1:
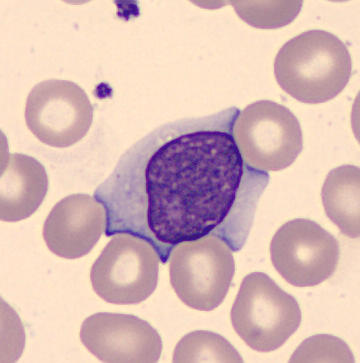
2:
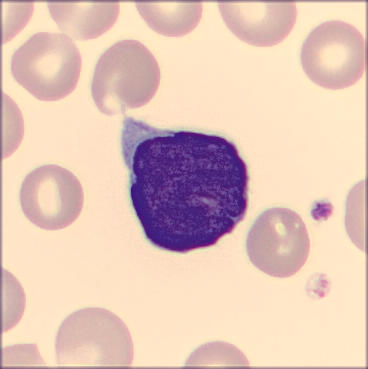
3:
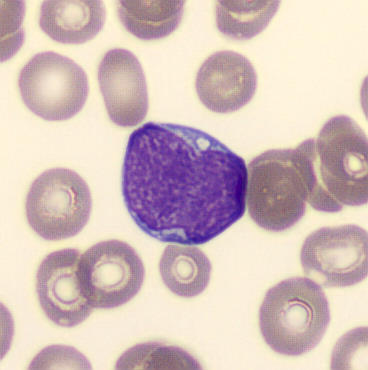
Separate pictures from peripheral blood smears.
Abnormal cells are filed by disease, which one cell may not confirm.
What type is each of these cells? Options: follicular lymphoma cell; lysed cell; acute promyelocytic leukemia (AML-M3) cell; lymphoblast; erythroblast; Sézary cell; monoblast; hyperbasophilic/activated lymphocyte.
1: hyperbasophilic/activated lymphocyte
2: Sézary cell
3: lymphoblast